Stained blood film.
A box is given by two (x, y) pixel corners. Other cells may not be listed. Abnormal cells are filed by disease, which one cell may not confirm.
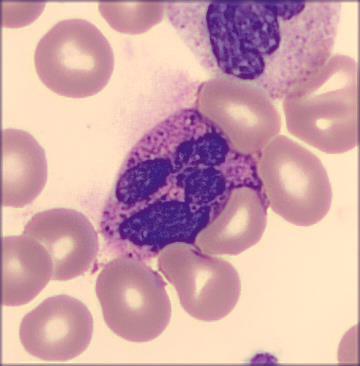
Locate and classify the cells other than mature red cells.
Basophil: (97, 74)-(240, 261)
Acute promyelocytic leukemia (AML-M3) cell: (152, 0)-(323, 83)